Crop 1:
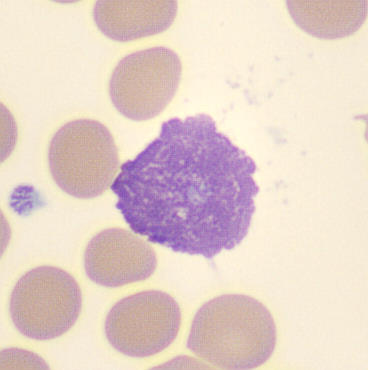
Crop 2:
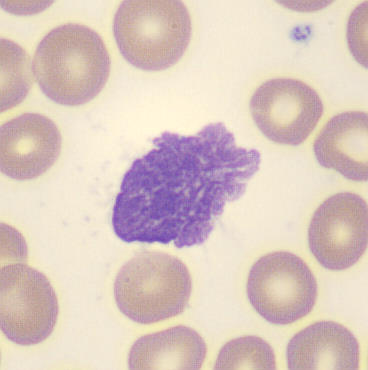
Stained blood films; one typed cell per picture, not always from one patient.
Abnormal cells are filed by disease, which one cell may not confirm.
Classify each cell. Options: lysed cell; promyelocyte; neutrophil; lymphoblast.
Crop 1: lysed cell
Crop 2: lysed cell